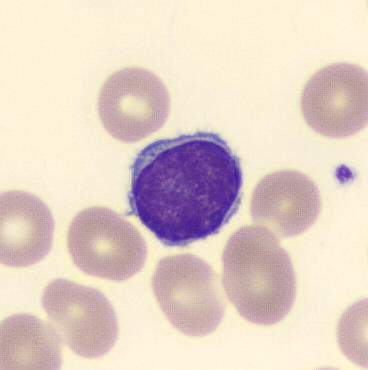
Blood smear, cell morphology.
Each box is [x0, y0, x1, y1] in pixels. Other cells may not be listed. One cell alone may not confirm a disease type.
Marginal zone lymphoma cell: [127, 128, 245, 248]